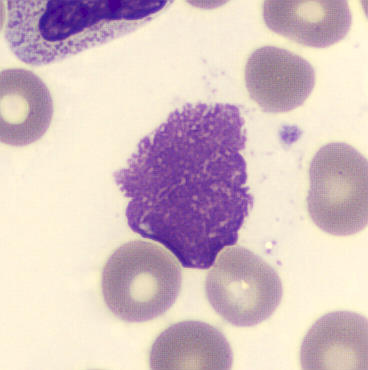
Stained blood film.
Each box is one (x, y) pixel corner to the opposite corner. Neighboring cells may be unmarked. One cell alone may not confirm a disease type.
(113, 102) to (255, 269): lysed cell